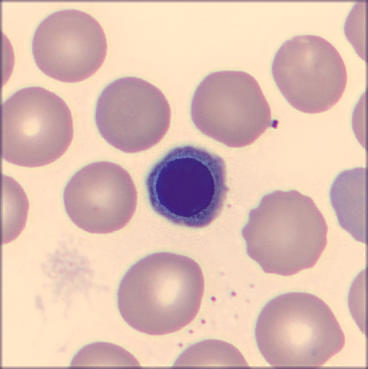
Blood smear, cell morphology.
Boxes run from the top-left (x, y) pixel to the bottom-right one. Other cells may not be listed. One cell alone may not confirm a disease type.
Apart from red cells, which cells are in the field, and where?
Erythroblast: (143, 142) to (230, 229)